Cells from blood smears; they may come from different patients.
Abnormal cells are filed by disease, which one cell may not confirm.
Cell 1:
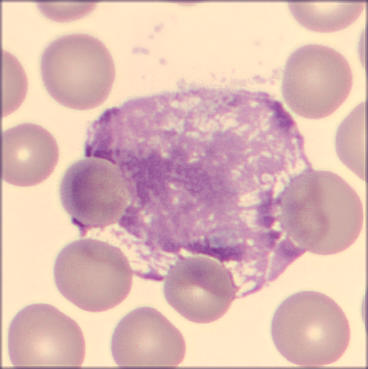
Lysed cell.
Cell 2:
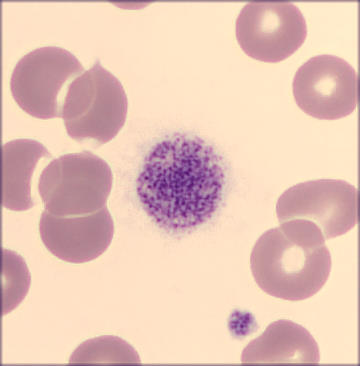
Giant platelet.
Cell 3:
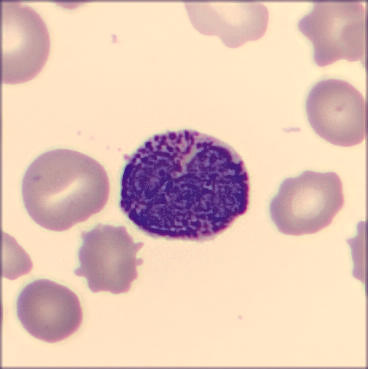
Basophil.
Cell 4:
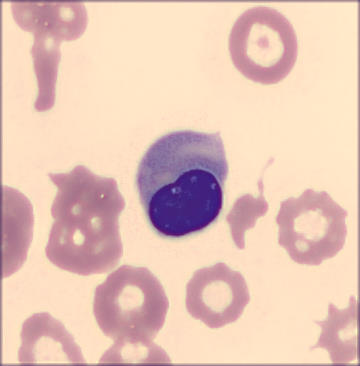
Erythroblast.
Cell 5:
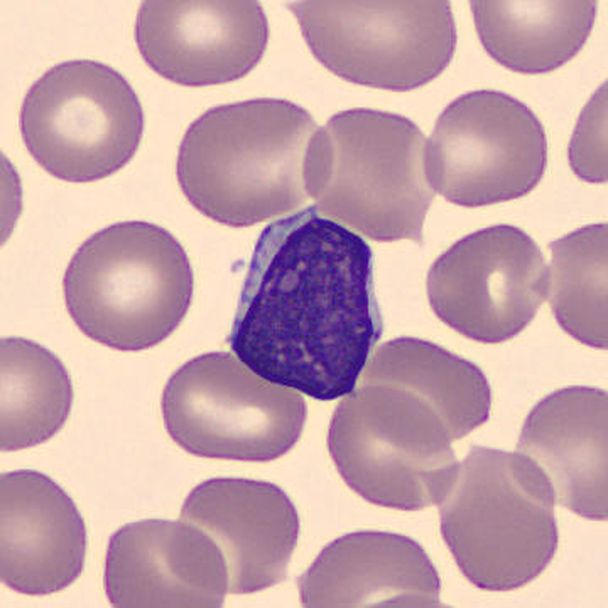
Chronic lymphocytic leukemia cell.
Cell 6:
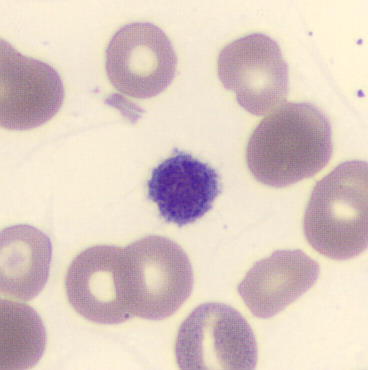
Giant platelet.